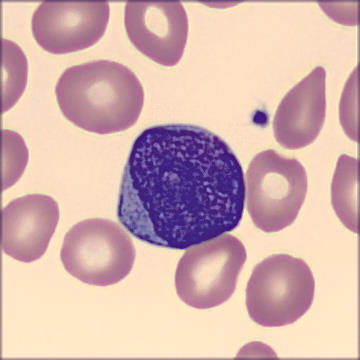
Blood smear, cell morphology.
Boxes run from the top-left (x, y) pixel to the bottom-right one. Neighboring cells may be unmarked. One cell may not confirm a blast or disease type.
(115, 120) to (247, 252): undifferentiated blast